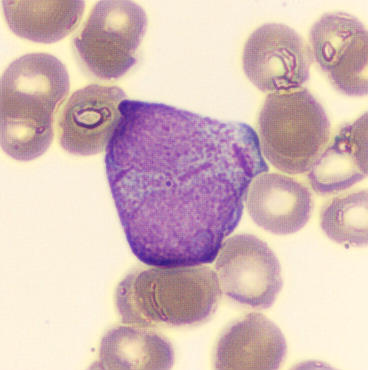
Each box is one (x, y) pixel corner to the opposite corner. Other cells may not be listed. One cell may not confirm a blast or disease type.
Peripheral blood smear.
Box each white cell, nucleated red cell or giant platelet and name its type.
Acute promyelocytic leukemia (AML-M3) cell: (100, 97) to (262, 274)